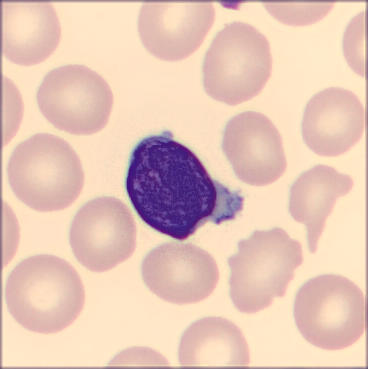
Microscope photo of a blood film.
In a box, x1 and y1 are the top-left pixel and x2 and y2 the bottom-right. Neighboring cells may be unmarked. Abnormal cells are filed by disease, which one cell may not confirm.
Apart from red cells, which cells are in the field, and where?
Sézary cell: x1=124 y1=128 x2=217 y2=240